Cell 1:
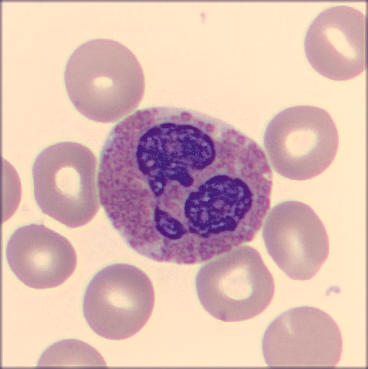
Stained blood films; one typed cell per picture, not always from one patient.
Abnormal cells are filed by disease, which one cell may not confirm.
Eosinophil.
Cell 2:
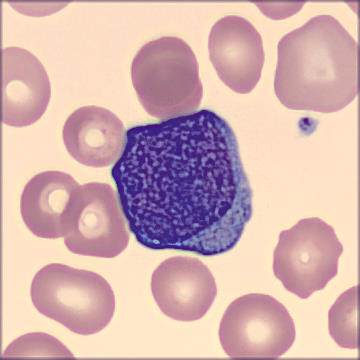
Lymphoblast.